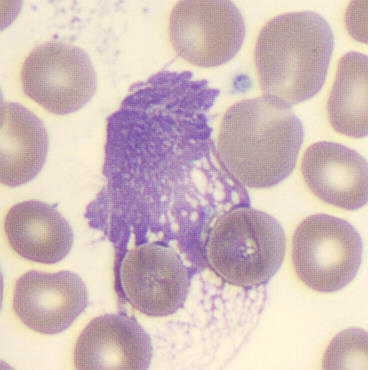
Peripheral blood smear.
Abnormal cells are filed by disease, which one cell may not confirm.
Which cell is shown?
Lysed cell.